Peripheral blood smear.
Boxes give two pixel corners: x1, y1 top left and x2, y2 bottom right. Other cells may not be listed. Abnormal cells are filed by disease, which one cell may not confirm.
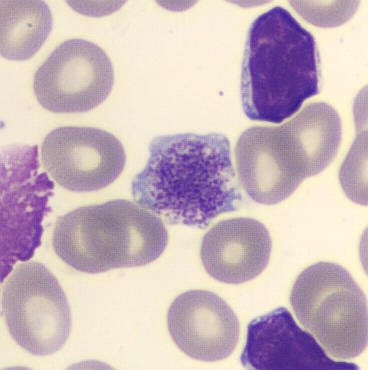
Giant platelet: x1=130 y1=127 x2=243 y2=230
Lymphocyte: x1=209 y1=306 x2=318 y2=370
Lymphocyte: x1=233 y1=0 x2=308 y2=123
3 cells are marked: lymphocyte (2) and giant platelet (1).